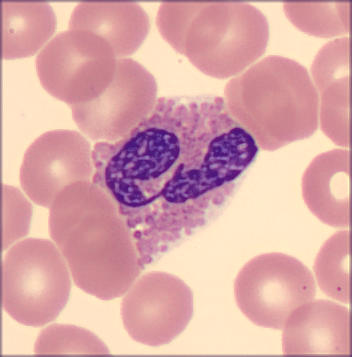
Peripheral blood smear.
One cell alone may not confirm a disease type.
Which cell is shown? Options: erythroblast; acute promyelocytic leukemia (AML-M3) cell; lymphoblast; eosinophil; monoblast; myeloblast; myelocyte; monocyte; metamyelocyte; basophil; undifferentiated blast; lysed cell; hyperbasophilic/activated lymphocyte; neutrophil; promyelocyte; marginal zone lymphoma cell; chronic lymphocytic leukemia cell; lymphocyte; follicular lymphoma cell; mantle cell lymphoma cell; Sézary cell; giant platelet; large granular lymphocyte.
Eosinophil.